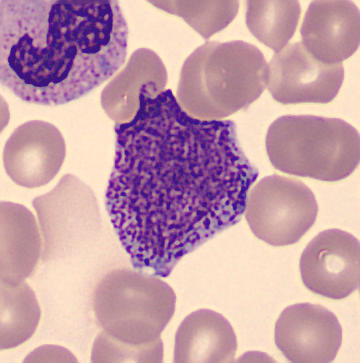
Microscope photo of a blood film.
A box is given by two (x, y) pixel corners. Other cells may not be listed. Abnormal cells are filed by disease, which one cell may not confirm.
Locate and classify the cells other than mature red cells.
Neutrophil: (0, 0)-(131, 108)
Promyelocyte: (100, 86)-(255, 280)